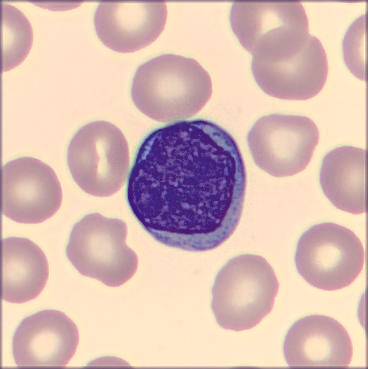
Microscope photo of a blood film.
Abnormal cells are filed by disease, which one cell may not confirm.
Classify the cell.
The cell is a chronic lymphocytic leukemia cell.